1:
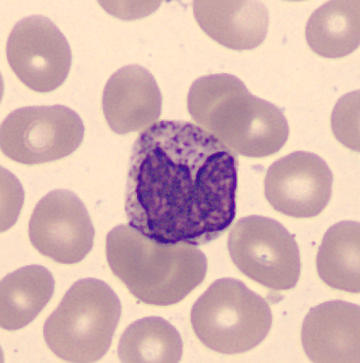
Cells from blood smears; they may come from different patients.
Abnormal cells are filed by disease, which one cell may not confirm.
Metamyelocyte.
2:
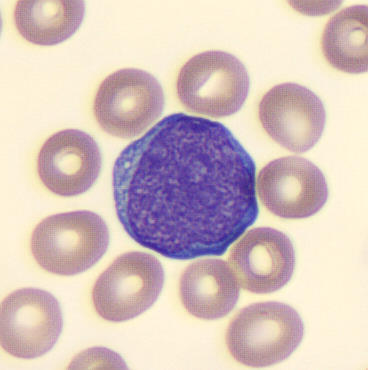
Undifferentiated blast.
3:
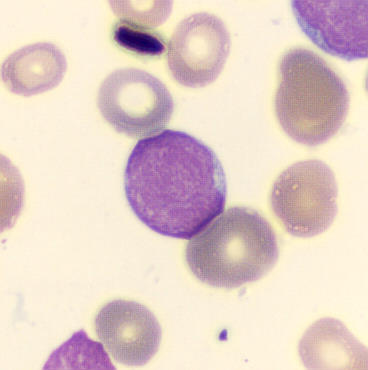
Lymphoblast.
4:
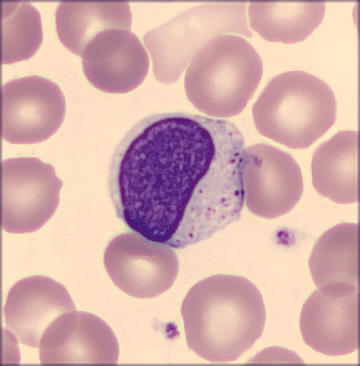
Large granular lymphocyte.
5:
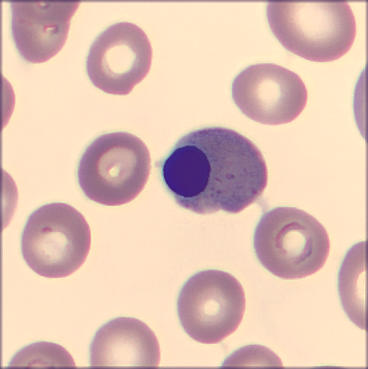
Erythroblast.
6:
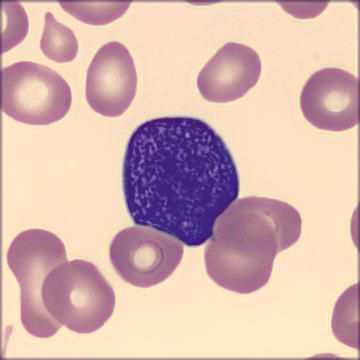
Undifferentiated blast.